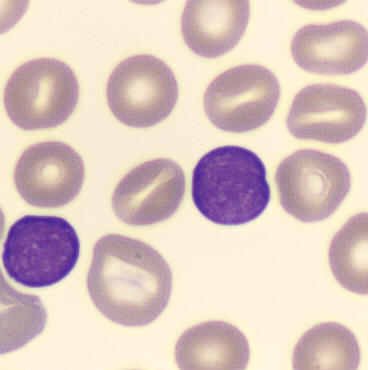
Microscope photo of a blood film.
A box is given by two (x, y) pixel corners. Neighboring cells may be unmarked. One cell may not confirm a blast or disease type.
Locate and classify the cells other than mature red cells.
Follicular lymphoma cell: (1, 211)-(82, 289)
Follicular lymphoma cell: (189, 141)-(271, 225)